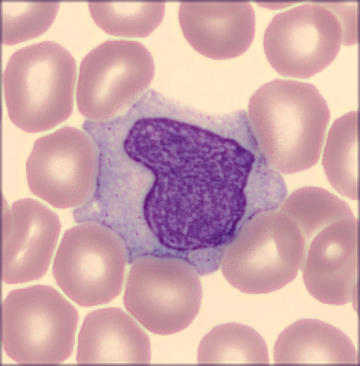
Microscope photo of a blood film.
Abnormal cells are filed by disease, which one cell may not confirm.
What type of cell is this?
Monocyte.